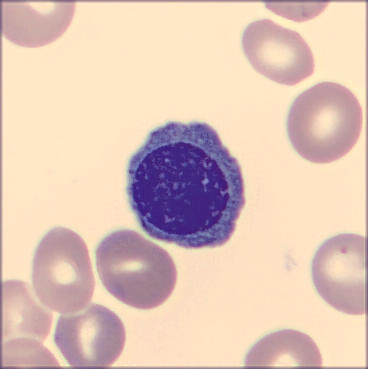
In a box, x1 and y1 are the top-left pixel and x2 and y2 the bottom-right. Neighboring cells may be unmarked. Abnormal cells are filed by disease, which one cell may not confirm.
Blood smear, cell morphology.
Erythroblast: x1=124 y1=118 x2=246 y2=249